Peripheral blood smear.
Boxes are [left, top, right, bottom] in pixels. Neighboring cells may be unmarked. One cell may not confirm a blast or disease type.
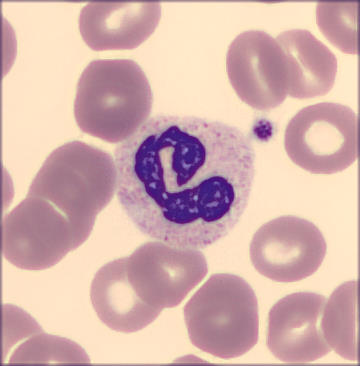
Neutrophil: [114, 111, 255, 249]